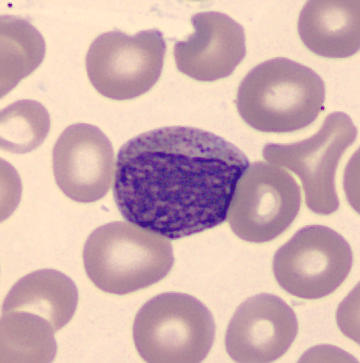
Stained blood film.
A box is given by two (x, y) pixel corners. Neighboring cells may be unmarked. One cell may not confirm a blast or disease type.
(112, 122)-(246, 241): myelocyte